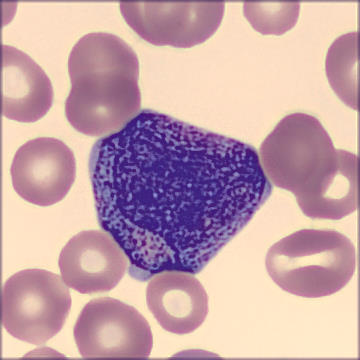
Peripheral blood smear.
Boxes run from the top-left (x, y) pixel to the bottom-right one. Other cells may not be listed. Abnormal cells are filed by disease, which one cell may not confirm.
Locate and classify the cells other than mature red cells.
Promyelocyte: (85, 106) to (272, 280)